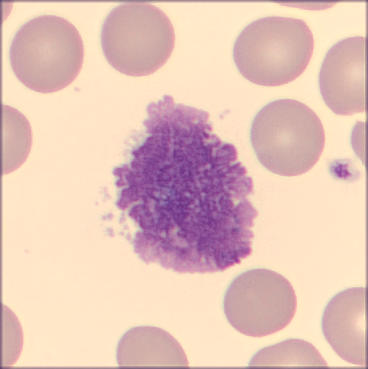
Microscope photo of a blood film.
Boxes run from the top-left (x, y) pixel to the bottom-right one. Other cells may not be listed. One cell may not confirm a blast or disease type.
Lysed cell: (108, 100) to (256, 275)